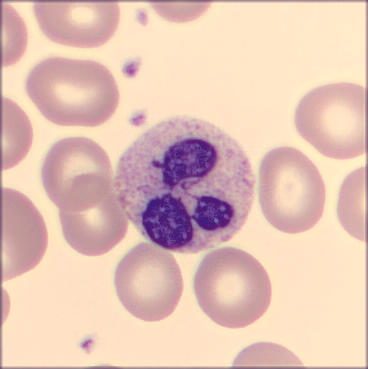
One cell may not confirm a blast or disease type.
Microscope photo of a blood film.
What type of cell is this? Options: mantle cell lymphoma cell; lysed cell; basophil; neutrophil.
This is a neutrophil.